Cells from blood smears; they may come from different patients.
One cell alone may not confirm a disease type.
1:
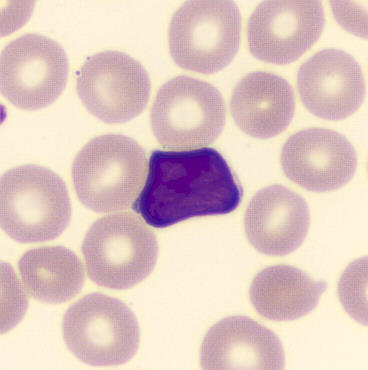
Follicular lymphoma cell.
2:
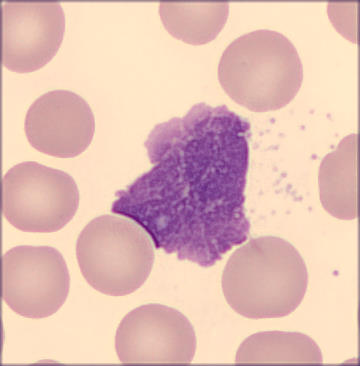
Lysed cell.
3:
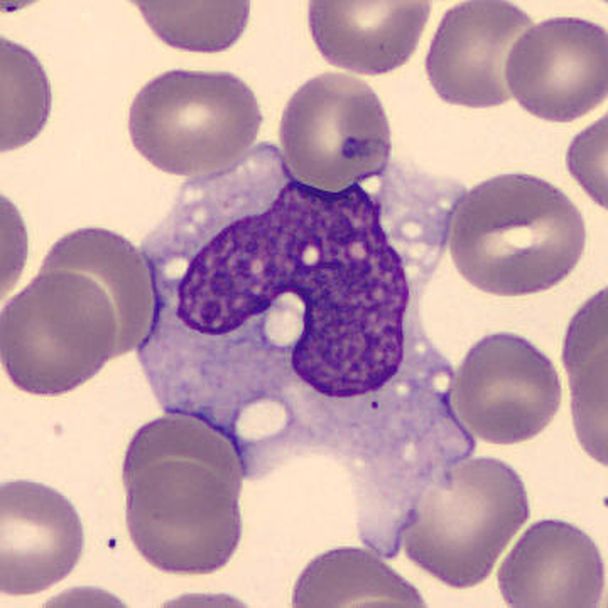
Monocyte.
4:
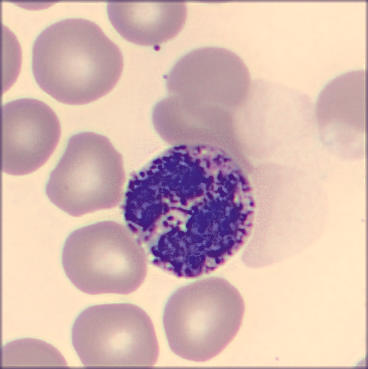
Basophil.
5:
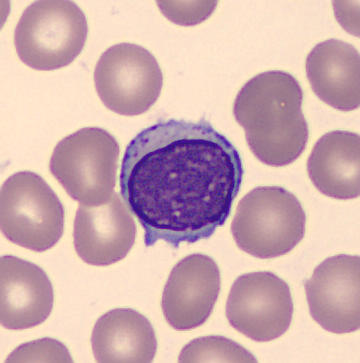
Large granular lymphocyte.
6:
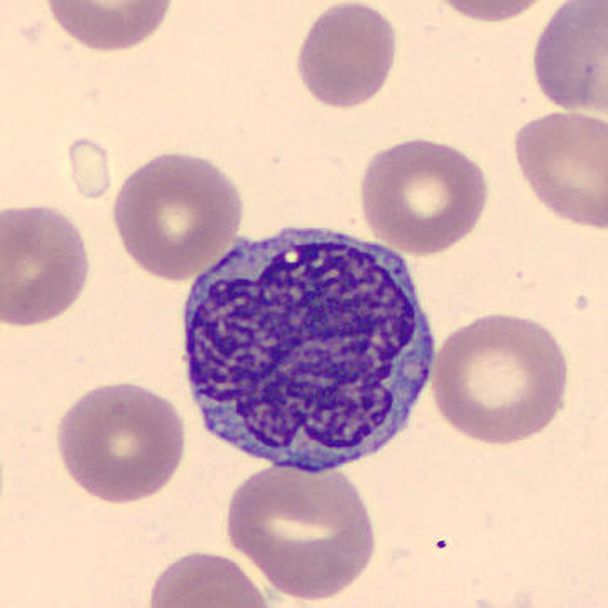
Monoblast.
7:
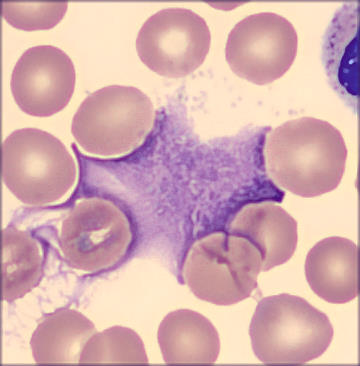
Lysed cell.
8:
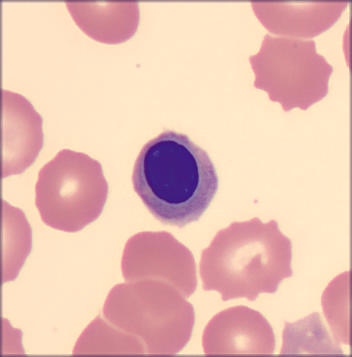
Erythroblast.